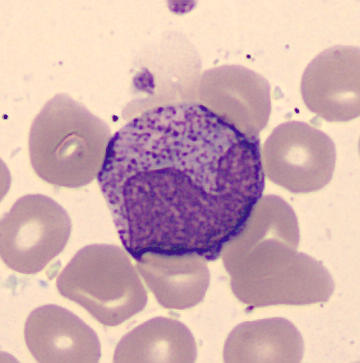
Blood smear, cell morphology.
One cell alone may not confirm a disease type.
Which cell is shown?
Metamyelocyte.